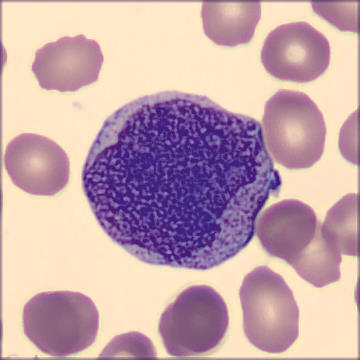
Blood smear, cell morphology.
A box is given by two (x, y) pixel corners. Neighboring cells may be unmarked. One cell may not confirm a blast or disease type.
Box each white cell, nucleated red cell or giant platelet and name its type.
Acute promyelocytic leukemia (AML-M3) cell: (80, 88)-(275, 274)